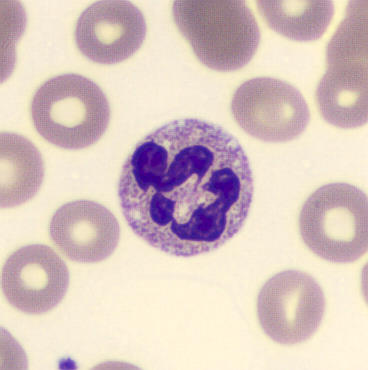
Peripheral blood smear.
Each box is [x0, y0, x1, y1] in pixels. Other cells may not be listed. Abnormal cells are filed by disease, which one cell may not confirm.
[115, 115, 258, 261]: neutrophil